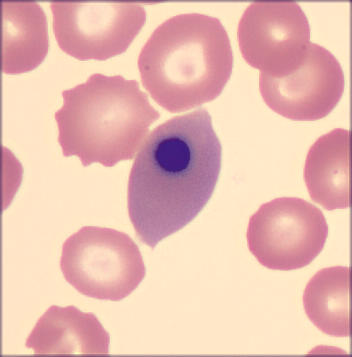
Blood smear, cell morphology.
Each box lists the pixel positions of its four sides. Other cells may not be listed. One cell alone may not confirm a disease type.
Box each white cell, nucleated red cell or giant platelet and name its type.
Erythroblast: left=127, top=110, right=222, bottom=246